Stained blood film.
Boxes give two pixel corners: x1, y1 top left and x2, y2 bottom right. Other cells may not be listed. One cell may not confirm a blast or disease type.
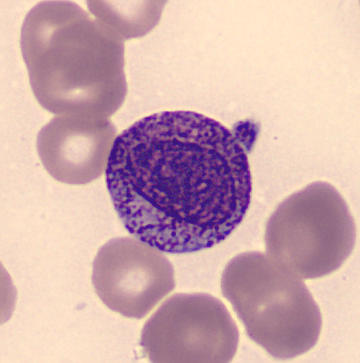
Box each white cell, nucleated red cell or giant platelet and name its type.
Promyelocyte: x1=102 y1=104 x2=260 y2=254